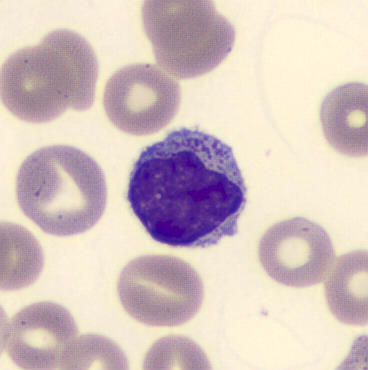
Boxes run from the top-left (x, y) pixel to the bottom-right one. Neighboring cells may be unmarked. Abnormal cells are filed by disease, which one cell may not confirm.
Microscope photo of a blood film.
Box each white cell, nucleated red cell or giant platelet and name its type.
Lymphocyte: (124, 124) to (250, 252)